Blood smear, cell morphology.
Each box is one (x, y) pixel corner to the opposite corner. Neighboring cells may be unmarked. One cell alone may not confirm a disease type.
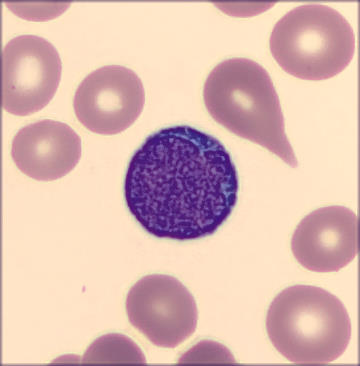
(122, 123) to (240, 242): lymphoblast